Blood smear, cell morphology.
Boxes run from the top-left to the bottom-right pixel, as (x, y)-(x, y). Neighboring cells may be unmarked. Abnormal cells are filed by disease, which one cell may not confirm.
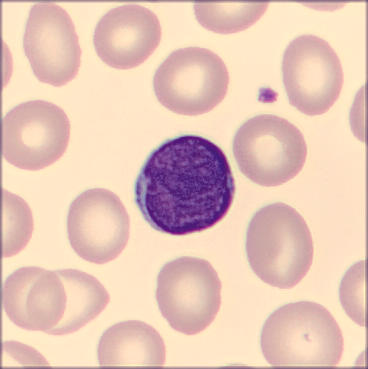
Sézary cell: (132, 132)-(236, 237)